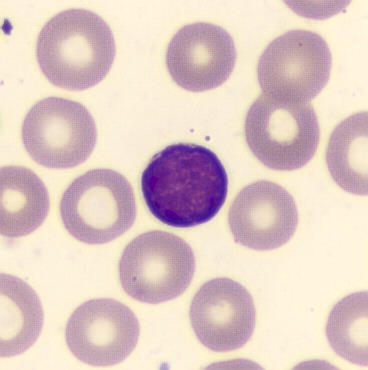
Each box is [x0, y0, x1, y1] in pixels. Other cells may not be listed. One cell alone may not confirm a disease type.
Microscope photo of a blood film.
Lymphocyte: [139, 138, 229, 229]